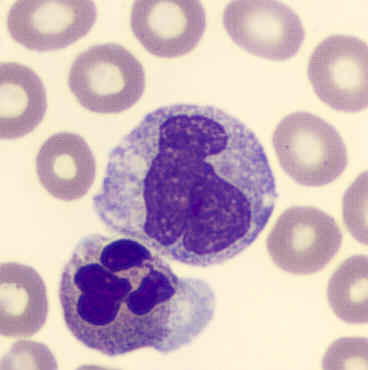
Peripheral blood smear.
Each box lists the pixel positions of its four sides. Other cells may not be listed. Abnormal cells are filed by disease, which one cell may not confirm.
left=92, top=99, right=279, bottom=271: monocyte